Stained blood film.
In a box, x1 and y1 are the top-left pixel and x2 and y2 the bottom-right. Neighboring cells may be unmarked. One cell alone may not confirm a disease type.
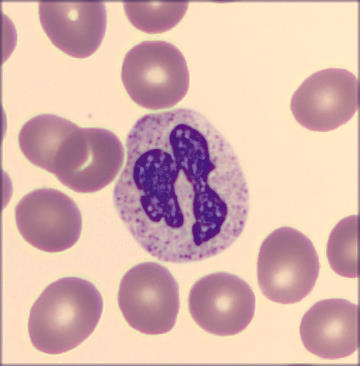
Neutrophil: x1=112 y1=107 x2=251 y2=263